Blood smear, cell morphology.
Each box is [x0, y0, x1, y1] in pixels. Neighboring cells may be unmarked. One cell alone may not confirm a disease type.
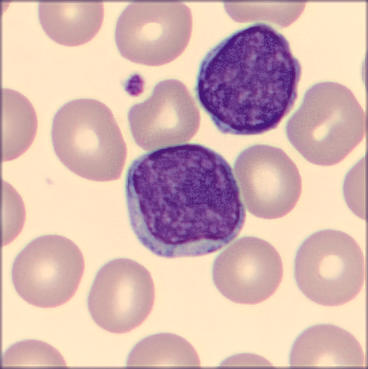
Chronic lymphocytic leukemia cell: [124, 142, 245, 258]
Chronic lymphocytic leukemia cell: [195, 25, 299, 134]